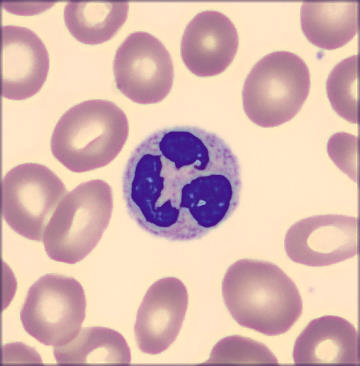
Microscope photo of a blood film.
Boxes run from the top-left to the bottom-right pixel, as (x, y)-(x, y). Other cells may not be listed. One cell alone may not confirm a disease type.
(122, 123)-(241, 243): neutrophil